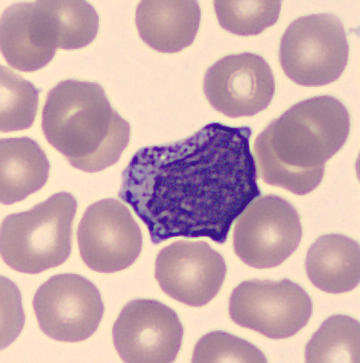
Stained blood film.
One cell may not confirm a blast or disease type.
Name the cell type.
This is a myelocyte.